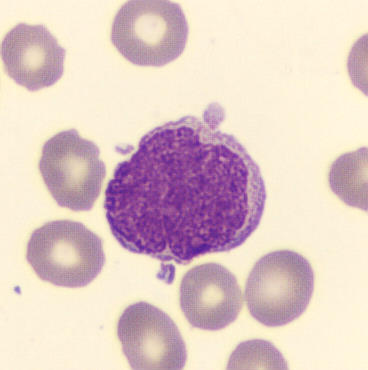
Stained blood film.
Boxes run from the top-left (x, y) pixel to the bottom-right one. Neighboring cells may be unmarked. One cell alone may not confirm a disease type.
(103, 113) to (268, 266): acute promyelocytic leukemia (AML-M3) cell